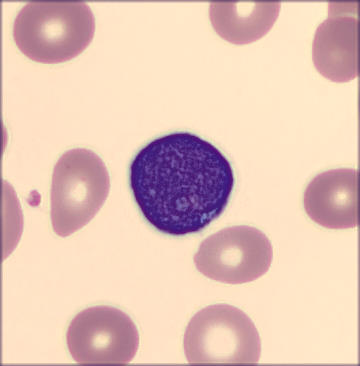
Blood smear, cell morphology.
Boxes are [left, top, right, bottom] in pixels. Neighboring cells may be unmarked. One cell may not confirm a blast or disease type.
Lymphoblast: [126, 128, 235, 237]